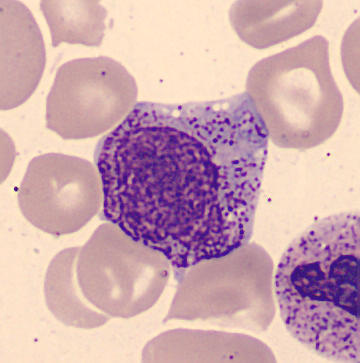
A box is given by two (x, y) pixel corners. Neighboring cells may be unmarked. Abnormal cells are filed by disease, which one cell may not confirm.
Stained blood film.
(91, 95)-(267, 271): promyelocyte